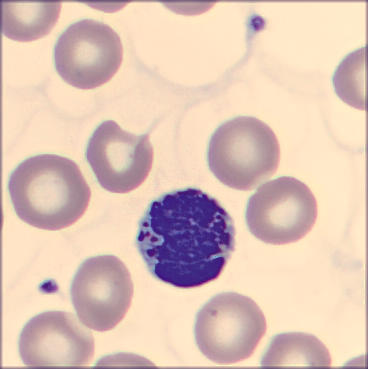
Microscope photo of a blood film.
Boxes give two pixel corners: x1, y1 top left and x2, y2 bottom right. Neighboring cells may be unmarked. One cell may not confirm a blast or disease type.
x1=135 y1=186 x2=236 y2=289: basophil